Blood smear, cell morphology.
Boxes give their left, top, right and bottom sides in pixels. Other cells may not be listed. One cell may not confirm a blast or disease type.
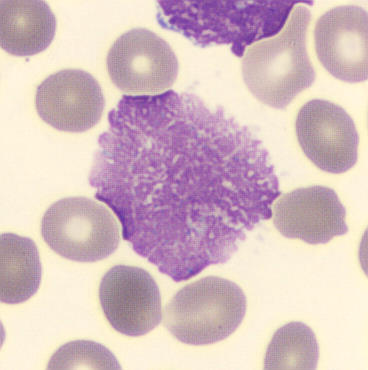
left=87, top=85, right=281, bottom=282: lysed cell